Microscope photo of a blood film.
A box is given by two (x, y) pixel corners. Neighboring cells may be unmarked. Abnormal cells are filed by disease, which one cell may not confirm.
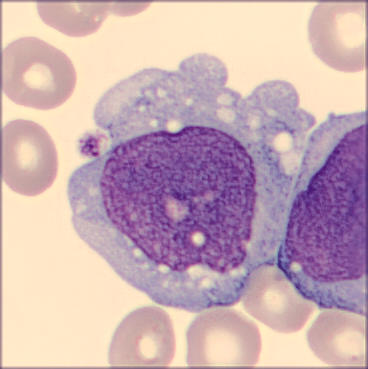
Monoblast: (49, 63)-(322, 328)
Monoblast: (296, 85)-(359, 317)